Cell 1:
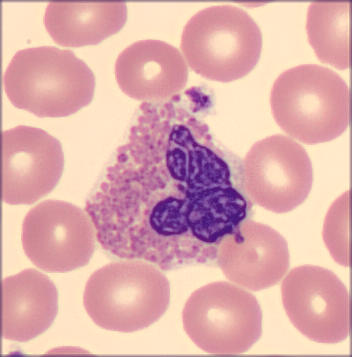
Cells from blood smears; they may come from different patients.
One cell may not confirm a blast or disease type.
Eosinophil.
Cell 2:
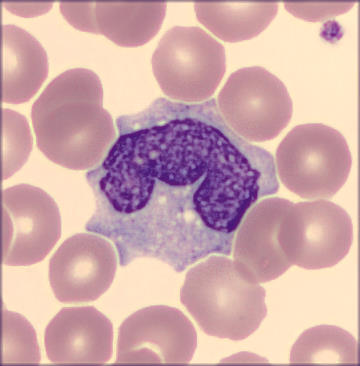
Monocyte.
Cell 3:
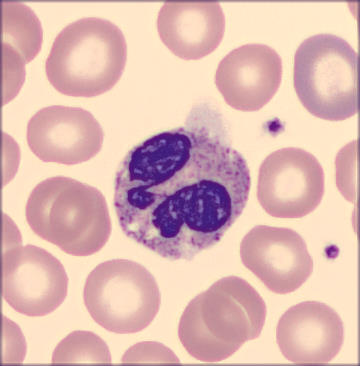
Neutrophil.
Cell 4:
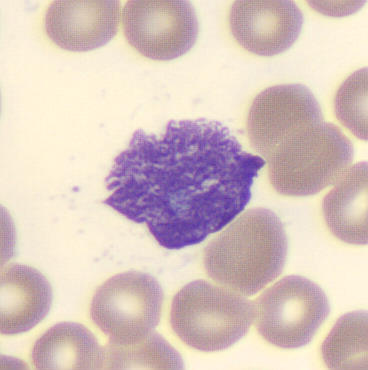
Lysed cell.
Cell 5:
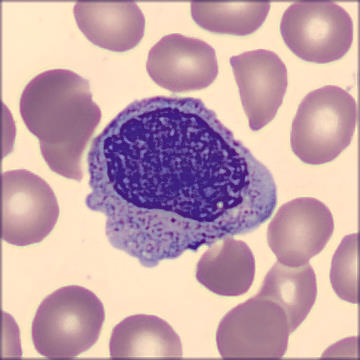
Acute promyelocytic leukemia (AML-M3) cell.
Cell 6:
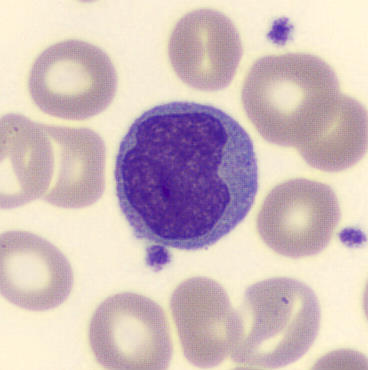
Monocyte.